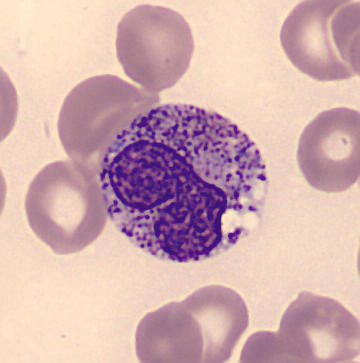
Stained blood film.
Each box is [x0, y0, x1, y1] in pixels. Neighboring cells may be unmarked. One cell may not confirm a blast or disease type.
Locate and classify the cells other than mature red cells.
Metamyelocyte: [96, 101, 267, 265]